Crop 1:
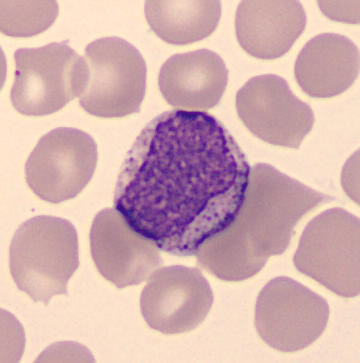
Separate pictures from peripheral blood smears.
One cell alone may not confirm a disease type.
Myelocyte.
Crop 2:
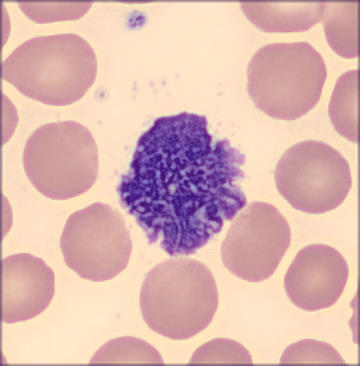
Lysed cell.
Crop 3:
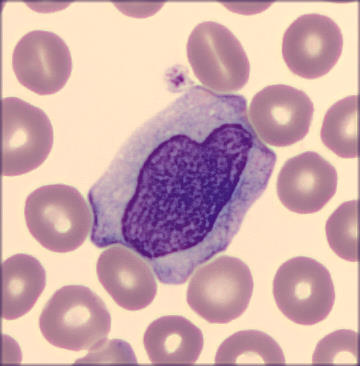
Hyperbasophilic/activated lymphocyte.
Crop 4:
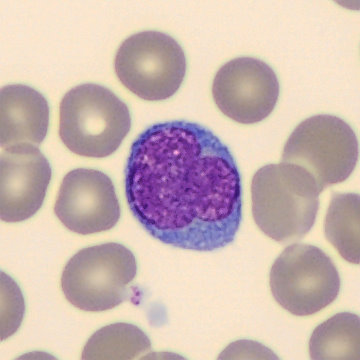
Lymphocyte.
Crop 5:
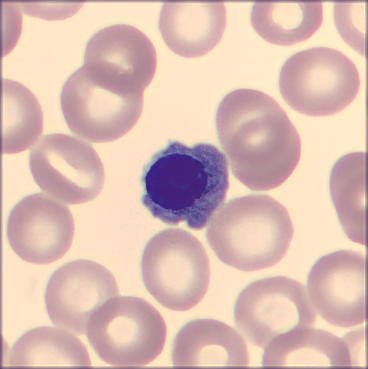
Erythroblast.
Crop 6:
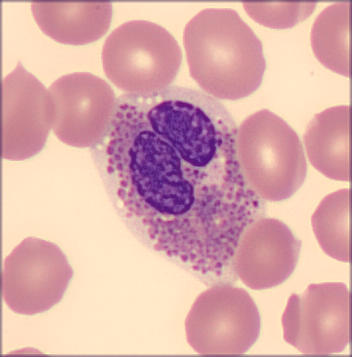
Eosinophil.